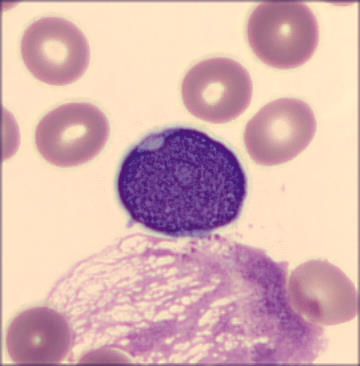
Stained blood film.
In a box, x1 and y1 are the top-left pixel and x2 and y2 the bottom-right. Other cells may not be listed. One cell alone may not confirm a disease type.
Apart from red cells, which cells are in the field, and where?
Lymphoblast: x1=115 y1=123 x2=247 y2=240